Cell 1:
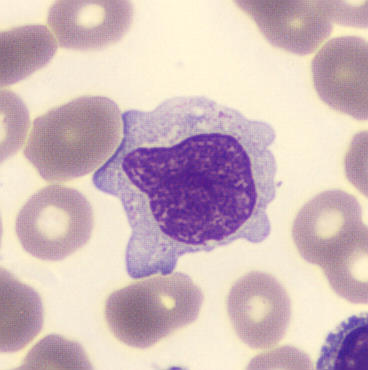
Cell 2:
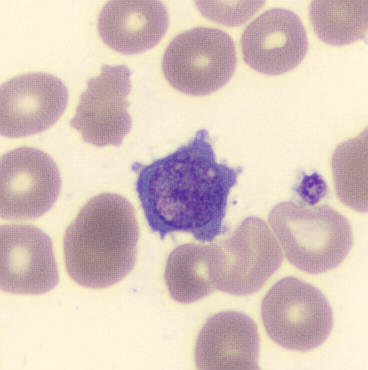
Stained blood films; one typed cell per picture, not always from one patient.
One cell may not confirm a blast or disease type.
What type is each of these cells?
Cell 1: hyperbasophilic/activated lymphocyte
Cell 2: giant platelet